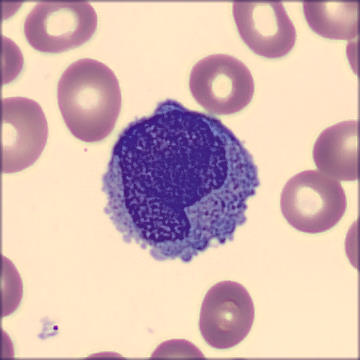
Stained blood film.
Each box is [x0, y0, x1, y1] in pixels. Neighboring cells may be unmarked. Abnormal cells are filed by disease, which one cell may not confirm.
[100, 99, 260, 263]: acute promyelocytic leukemia (AML-M3) cell